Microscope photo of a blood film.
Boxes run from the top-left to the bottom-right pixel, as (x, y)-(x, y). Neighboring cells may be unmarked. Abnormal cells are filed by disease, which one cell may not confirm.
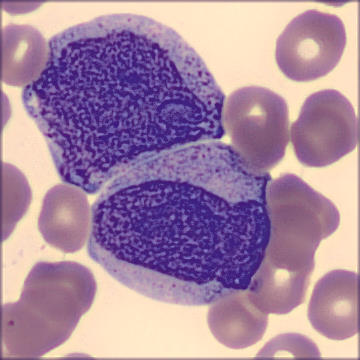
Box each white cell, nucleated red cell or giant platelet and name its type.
Acute promyelocytic leukemia (AML-M3) cell: (26, 20)-(223, 199)
Acute promyelocytic leukemia (AML-M3) cell: (88, 143)-(269, 307)